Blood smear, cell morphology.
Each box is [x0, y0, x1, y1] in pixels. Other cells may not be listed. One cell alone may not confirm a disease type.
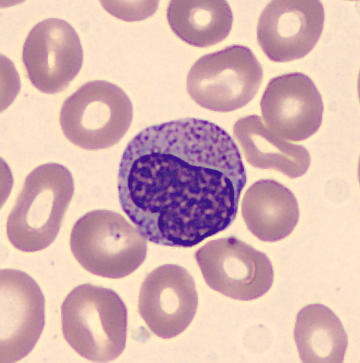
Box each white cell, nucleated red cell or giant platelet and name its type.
Metamyelocyte: [115, 115, 247, 250]